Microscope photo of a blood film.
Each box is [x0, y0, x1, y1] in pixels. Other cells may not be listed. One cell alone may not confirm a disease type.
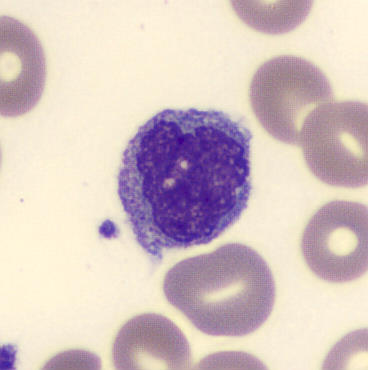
[116, 101, 256, 257]: monocyte